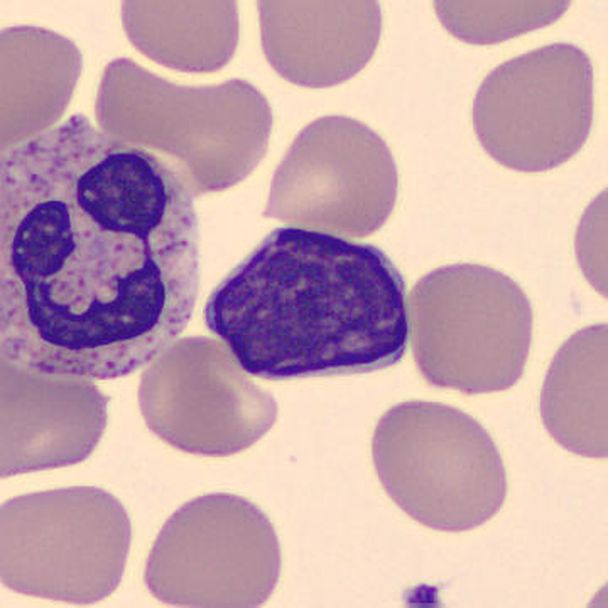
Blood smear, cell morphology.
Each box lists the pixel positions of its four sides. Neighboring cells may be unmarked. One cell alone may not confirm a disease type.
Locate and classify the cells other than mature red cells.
Neutrophil: left=0, top=114, right=203, bottom=383
Chronic lymphocytic leukemia cell: left=205, top=223, right=413, bottom=382